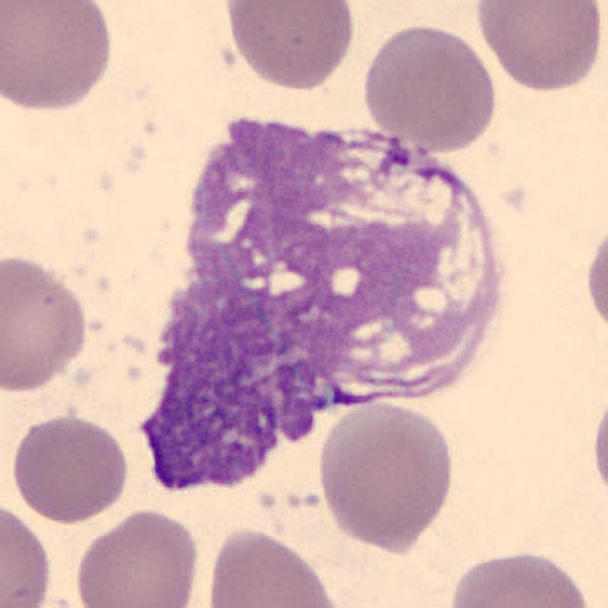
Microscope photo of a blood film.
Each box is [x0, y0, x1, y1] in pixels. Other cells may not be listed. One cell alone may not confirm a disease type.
Lysed cell: [150, 113, 499, 489]